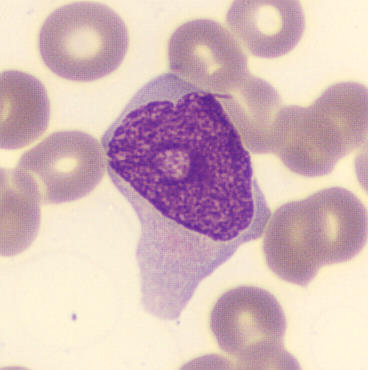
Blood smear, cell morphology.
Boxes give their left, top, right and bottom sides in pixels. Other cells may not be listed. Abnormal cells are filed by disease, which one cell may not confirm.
left=100, top=63, right=270, bottom=326: myeloblast